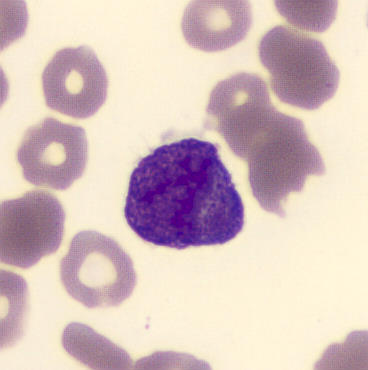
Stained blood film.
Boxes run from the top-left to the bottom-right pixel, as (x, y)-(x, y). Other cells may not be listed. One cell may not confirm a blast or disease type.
(123, 135)-(245, 251): acute promyelocytic leukemia (AML-M3) cell